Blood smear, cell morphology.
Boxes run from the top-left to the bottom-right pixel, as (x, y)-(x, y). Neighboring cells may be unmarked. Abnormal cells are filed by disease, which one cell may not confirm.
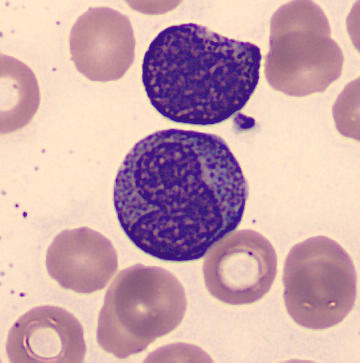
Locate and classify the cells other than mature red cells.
Metamyelocyte: (109, 126)-(248, 263)
Undifferentiated blast: (122, 7)-(278, 111)